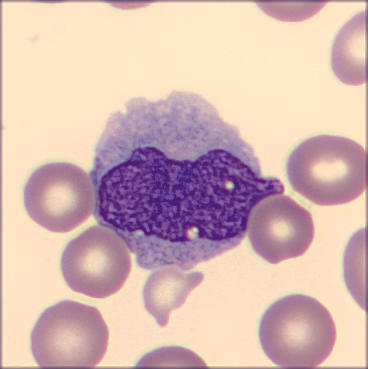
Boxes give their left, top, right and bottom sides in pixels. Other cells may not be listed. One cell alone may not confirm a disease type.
Microscope photo of a blood film.
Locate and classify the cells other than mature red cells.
Monocyte: left=88, top=90, right=267, bottom=272